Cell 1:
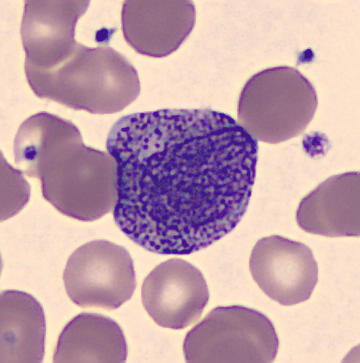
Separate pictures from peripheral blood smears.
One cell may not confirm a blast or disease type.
Promyelocyte.
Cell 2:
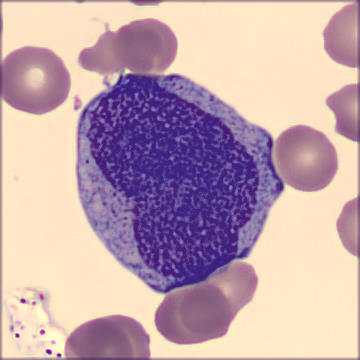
Acute promyelocytic leukemia (AML-M3) cell.